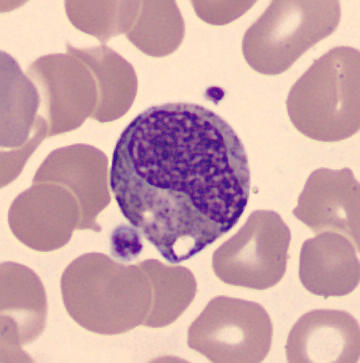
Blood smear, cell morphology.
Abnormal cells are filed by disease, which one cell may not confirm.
Myelocyte.